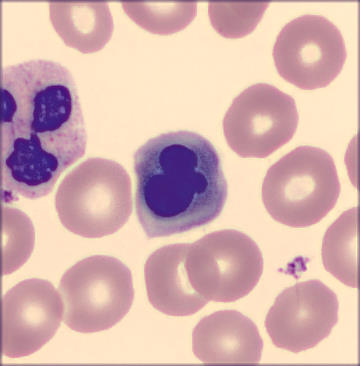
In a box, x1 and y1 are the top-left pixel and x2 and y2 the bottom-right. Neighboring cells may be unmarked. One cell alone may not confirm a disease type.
Peripheral blood smear.
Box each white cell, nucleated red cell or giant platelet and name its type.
Neutrophil: x1=0 y1=61 x2=87 y2=202
Erythroblast: x1=132 y1=128 x2=226 y2=238